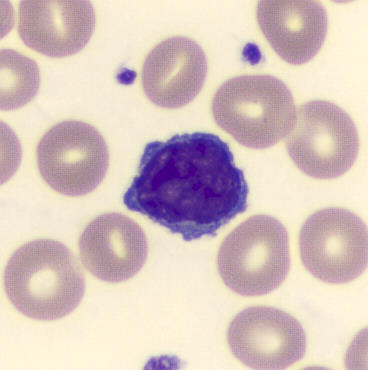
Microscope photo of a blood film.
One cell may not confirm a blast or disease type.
Lymphocyte.